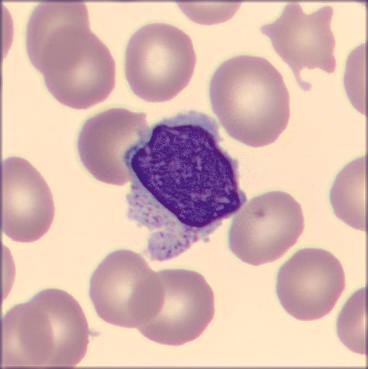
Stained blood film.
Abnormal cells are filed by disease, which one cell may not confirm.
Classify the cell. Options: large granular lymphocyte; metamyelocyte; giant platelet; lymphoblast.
Large granular lymphocyte.